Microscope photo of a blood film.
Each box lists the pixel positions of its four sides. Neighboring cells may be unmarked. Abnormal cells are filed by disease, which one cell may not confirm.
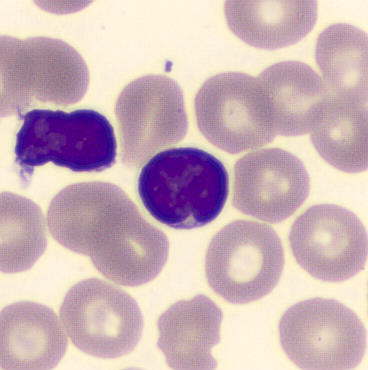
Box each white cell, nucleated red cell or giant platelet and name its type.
Follicular lymphoma cell: left=15, top=104, right=116, bottom=173
Follicular lymphoma cell: left=137, top=145, right=229, bottom=230